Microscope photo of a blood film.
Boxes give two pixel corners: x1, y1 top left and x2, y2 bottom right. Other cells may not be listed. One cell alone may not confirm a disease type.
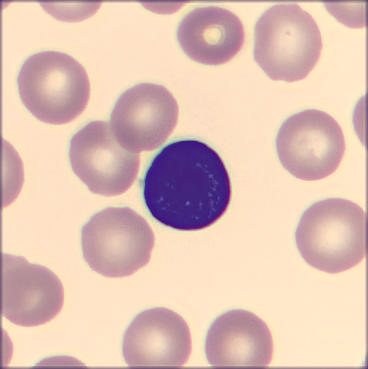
x1=141 y1=135 x2=232 y2=232: lymphoblast